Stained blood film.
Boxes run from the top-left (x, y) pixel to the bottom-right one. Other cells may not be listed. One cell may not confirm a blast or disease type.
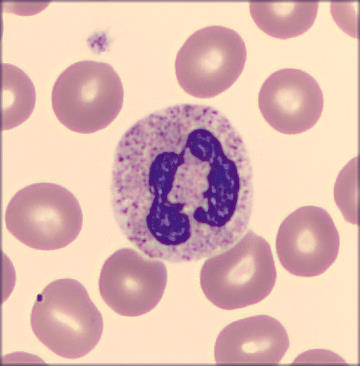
Neutrophil: (110, 102) to (254, 264)